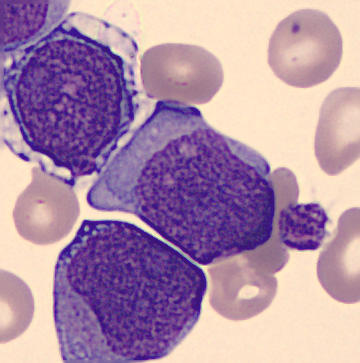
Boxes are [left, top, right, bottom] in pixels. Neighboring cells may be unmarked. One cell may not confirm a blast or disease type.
Blood smear, cell morphology.
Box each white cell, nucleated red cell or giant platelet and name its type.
Myeloblast: [1, 9, 145, 180]
Myeloblast: [50, 218, 205, 363]
Myeloblast: [88, 102, 274, 268]
3 cells are marked: myeloblast (3).